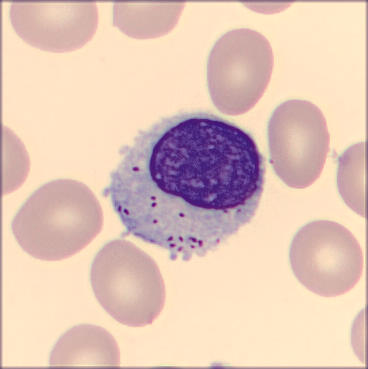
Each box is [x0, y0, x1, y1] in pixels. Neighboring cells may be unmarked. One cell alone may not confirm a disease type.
Stained blood film.
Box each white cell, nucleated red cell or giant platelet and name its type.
Large granular lymphocyte: [107, 109, 267, 262]